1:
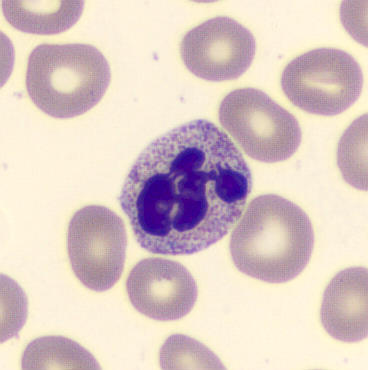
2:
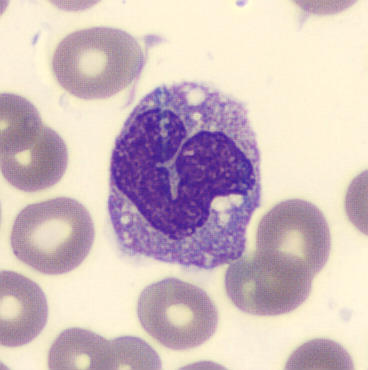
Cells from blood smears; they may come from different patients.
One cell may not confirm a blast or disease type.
1: neutrophil
2: monocyte